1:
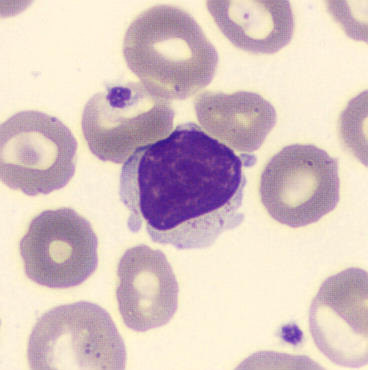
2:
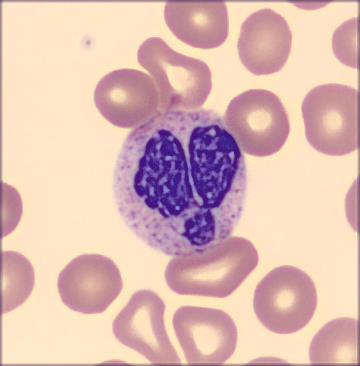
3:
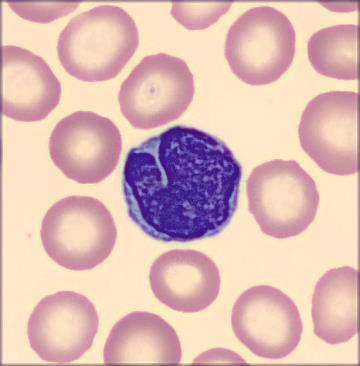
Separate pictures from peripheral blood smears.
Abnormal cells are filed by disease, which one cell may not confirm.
1: large granular lymphocyte
2: neutrophil
3: follicular lymphoma cell